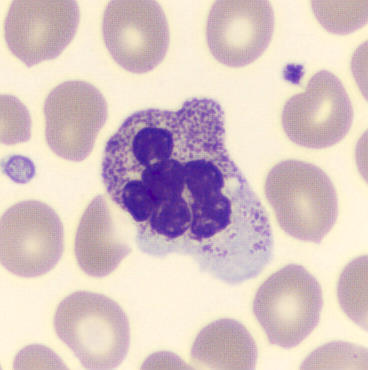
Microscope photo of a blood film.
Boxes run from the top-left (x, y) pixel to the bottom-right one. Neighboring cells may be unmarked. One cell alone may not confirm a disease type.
Neutrophil: (102, 95) to (271, 284)